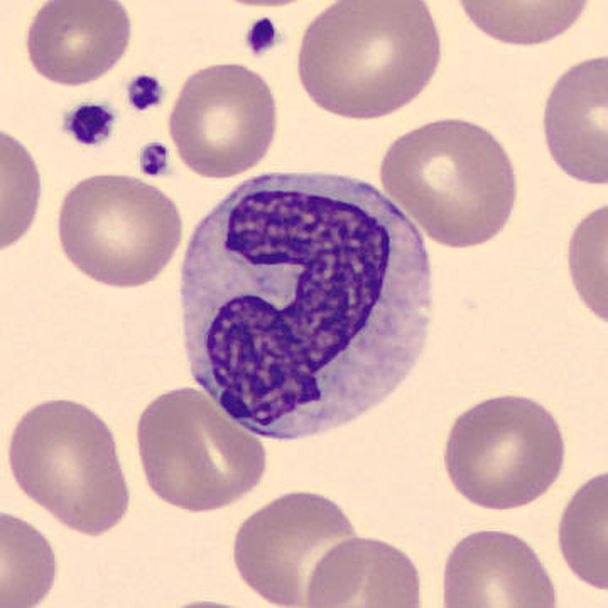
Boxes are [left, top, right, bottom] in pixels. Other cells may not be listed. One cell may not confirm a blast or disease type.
Peripheral blood smear.
Monocyte: [178, 171, 434, 442]